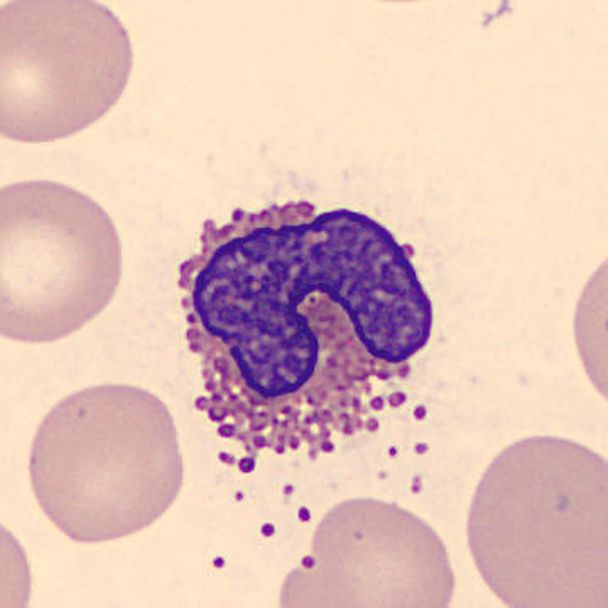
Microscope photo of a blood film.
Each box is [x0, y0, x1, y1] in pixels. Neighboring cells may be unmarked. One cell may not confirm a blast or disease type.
[177, 194, 433, 460]: eosinophil